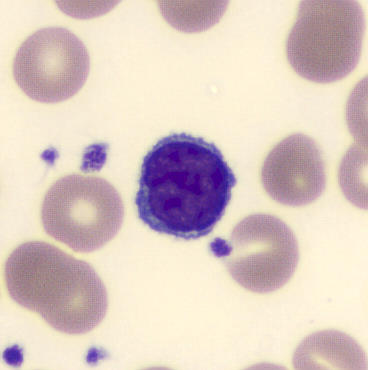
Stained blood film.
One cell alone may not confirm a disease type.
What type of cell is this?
The cell is a lymphocyte.